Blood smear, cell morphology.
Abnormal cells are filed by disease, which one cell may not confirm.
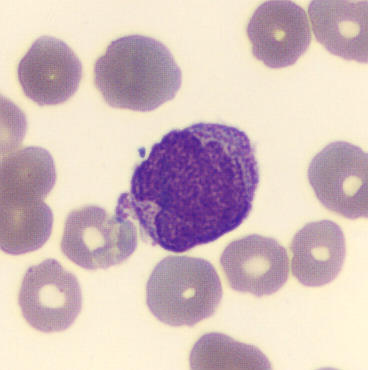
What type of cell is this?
The cell is an acute promyelocytic leukemia (AML-M3) cell.